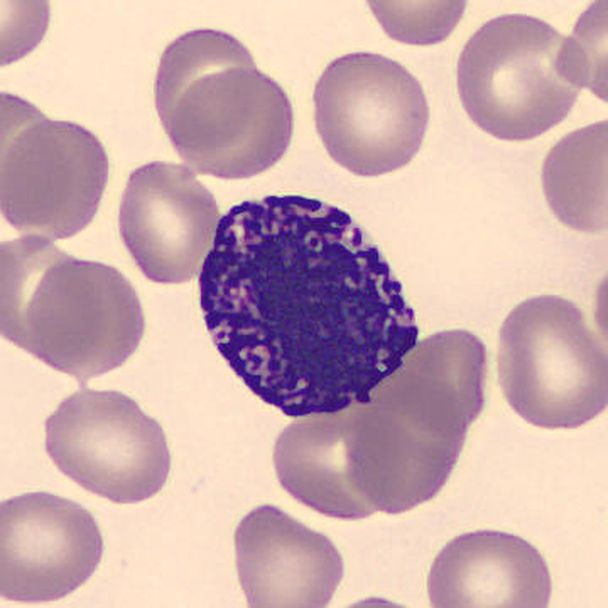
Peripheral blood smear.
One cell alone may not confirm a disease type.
Basophil.